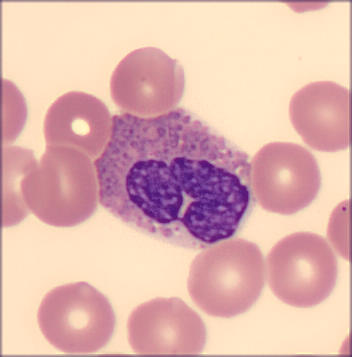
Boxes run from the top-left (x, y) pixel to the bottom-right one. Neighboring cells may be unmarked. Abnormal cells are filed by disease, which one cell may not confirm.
Blood smear, cell morphology.
Eosinophil: (93, 106) to (252, 253)